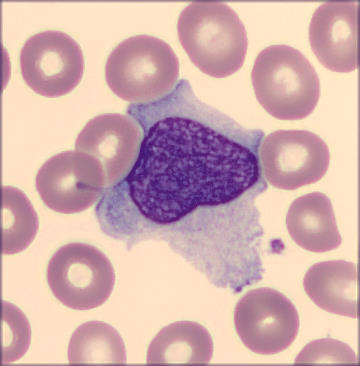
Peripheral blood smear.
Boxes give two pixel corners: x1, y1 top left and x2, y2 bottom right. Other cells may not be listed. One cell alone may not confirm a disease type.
x1=97 y1=82 x2=266 y2=293: hyperbasophilic/activated lymphocyte